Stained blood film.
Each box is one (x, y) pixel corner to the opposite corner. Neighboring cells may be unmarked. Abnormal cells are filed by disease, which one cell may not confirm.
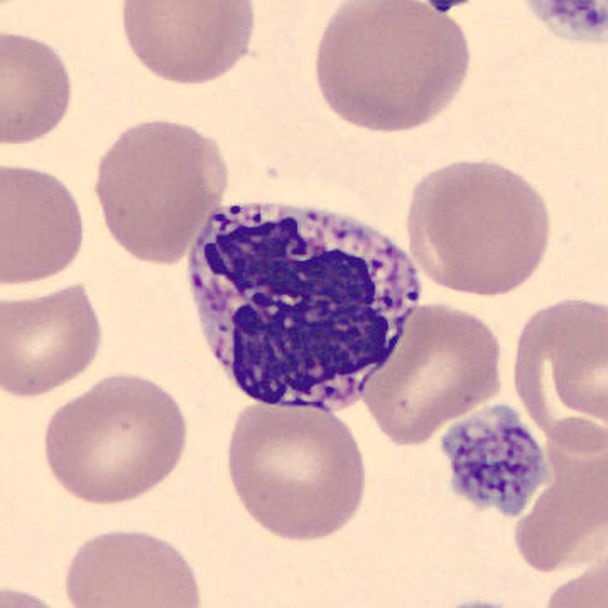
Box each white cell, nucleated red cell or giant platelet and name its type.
Basophil: (186, 195) to (416, 410)